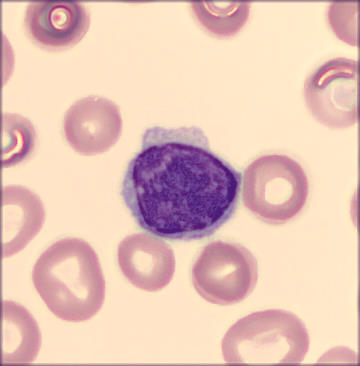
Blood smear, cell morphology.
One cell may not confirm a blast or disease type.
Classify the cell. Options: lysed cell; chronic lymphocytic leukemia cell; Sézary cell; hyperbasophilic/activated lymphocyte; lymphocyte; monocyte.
Chronic lymphocytic leukemia cell.